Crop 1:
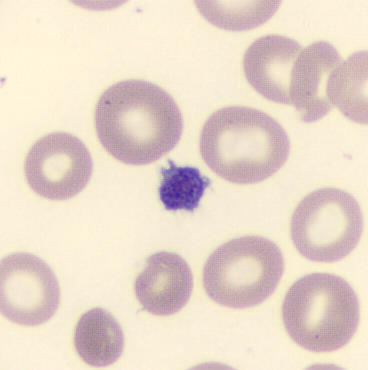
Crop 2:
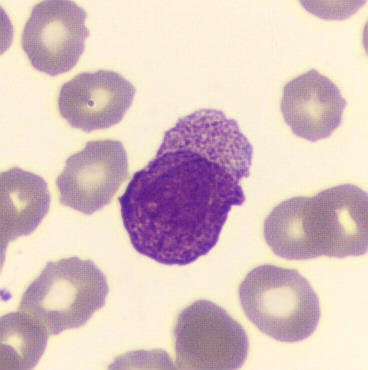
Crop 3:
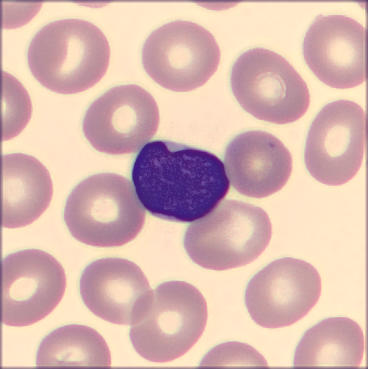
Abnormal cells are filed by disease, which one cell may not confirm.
Stained blood films; one typed cell per picture, not always from one patient.
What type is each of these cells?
Crop 1: giant platelet
Crop 2: acute promyelocytic leukemia (AML-M3) cell
Crop 3: follicular lymphoma cell